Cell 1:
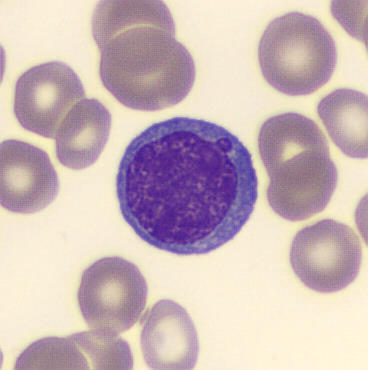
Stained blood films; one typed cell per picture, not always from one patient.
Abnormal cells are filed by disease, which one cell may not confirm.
Hyperbasophilic/activated lymphocyte.
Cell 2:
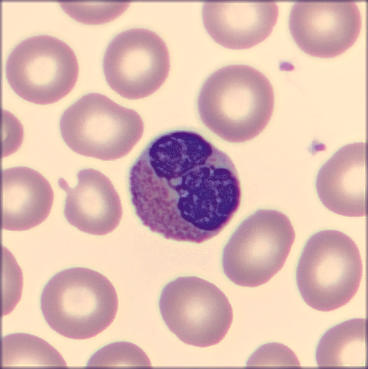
Eosinophil.
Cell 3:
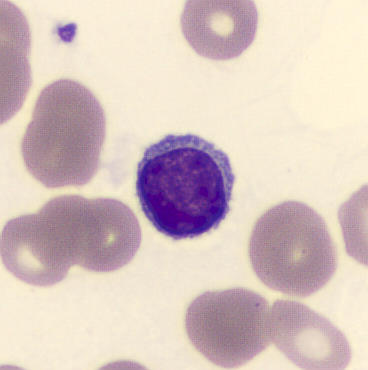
Lymphocyte.
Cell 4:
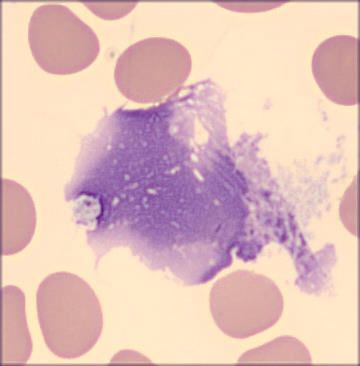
Lysed cell.
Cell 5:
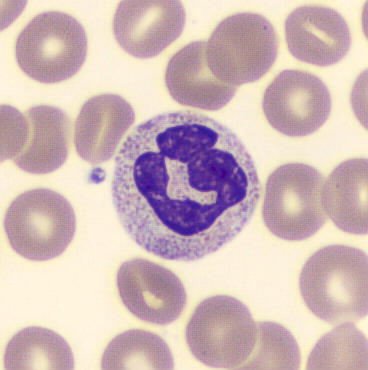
Neutrophil.
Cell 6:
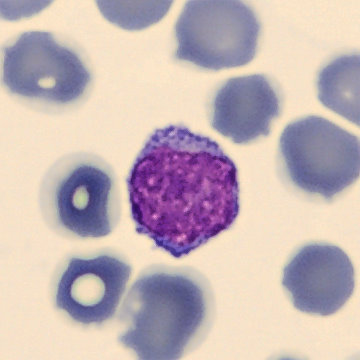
Chronic lymphocytic leukemia cell.